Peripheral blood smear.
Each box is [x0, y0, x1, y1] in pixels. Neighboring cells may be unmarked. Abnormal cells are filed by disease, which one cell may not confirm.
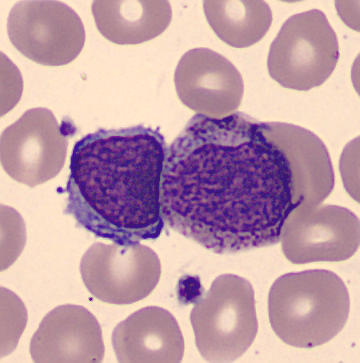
[50, 109, 168, 256]: lymphocyte
[159, 108, 300, 255]: myelocyte